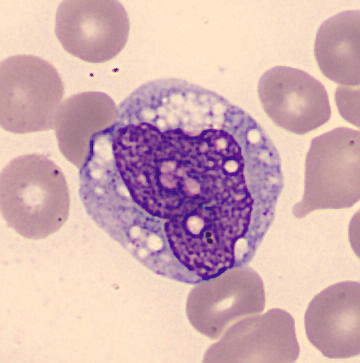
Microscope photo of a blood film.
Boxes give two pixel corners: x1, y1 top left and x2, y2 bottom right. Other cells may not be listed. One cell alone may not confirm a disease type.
Monoblast: x1=79 y1=73 x2=285 y2=285